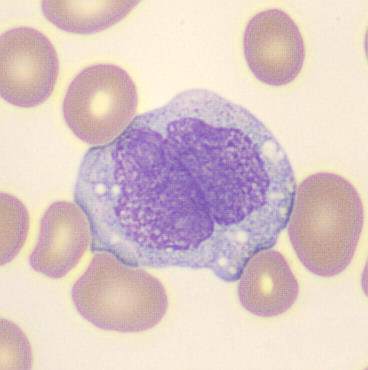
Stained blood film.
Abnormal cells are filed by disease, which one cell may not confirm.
The cell is a monocyte.